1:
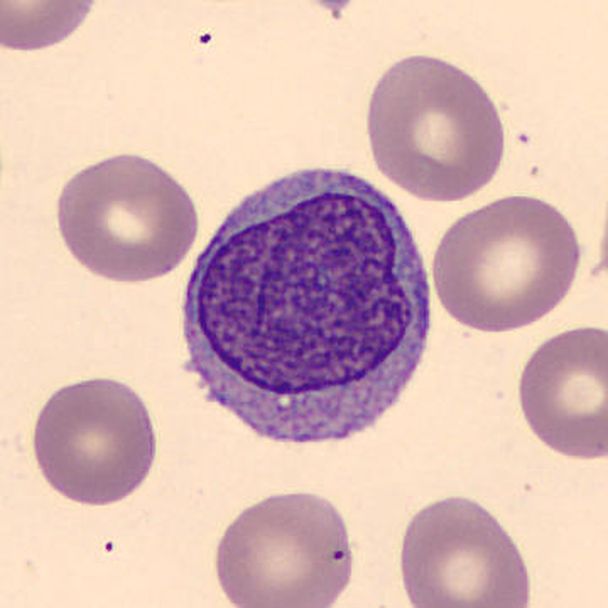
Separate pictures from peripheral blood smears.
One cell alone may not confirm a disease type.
Monocyte.
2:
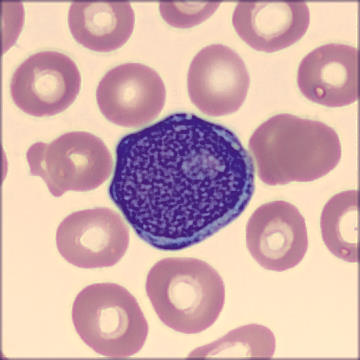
Undifferentiated blast.
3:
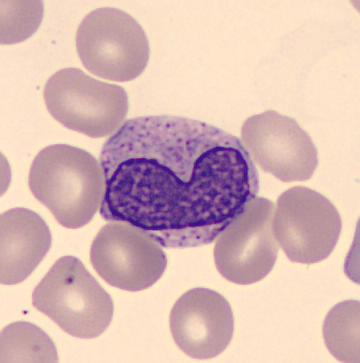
Metamyelocyte.
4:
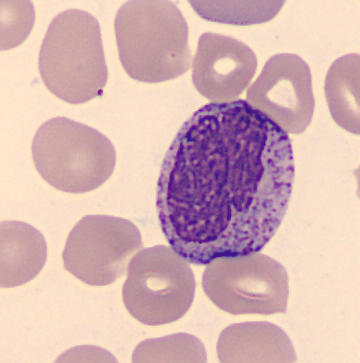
Myelocyte.